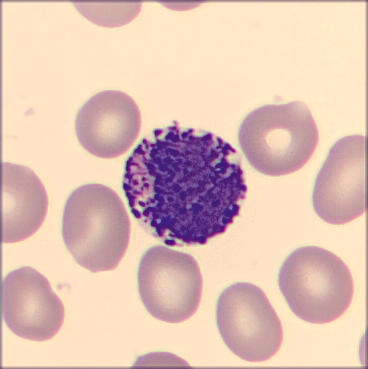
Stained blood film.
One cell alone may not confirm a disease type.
This is a basophil.